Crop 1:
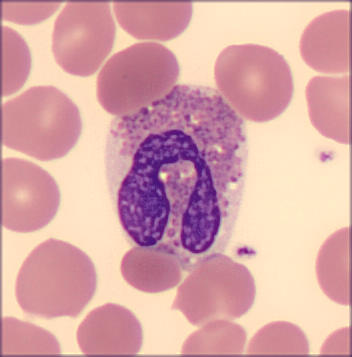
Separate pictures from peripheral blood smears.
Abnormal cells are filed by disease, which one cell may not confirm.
Eosinophil.
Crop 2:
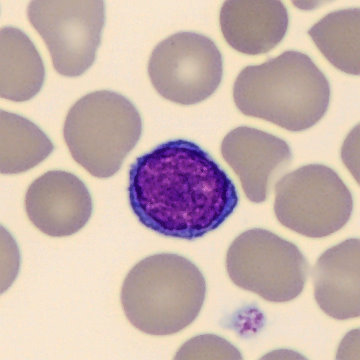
Lymphocyte.
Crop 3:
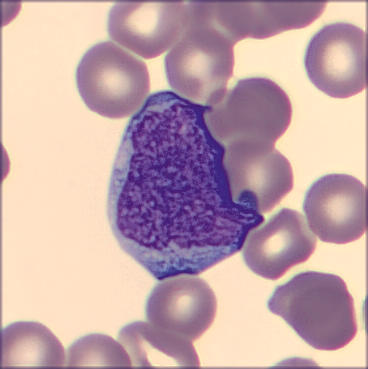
Lymphoblast.
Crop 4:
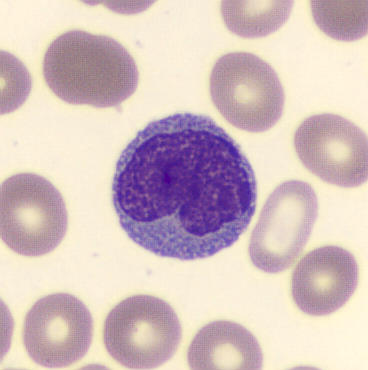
Monocyte.